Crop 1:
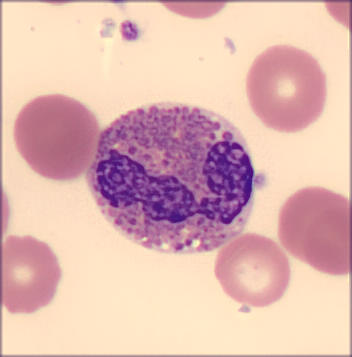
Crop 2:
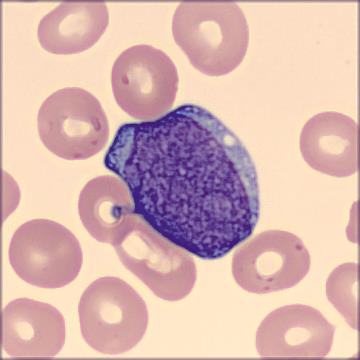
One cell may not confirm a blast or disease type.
Cells from blood smears; they may come from different patients.
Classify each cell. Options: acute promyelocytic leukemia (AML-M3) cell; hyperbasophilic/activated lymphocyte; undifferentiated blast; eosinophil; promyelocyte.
Crop 1: eosinophil
Crop 2: undifferentiated blast